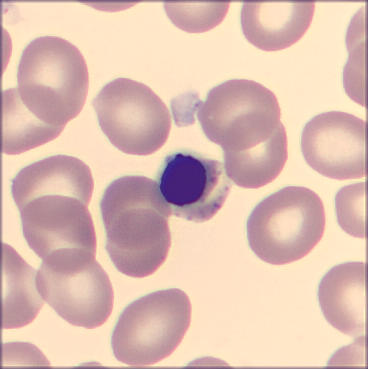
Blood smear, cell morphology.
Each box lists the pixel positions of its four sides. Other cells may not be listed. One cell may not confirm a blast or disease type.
left=155, top=150, right=228, bottom=222: erythroblast